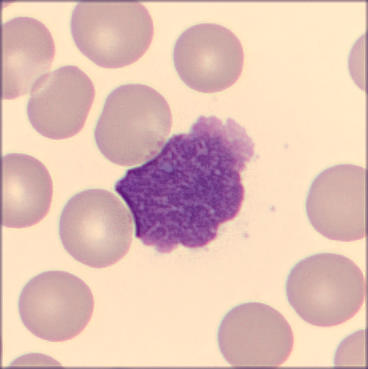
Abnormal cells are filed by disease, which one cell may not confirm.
Microscope photo of a blood film.
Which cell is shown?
This is a lysed cell.